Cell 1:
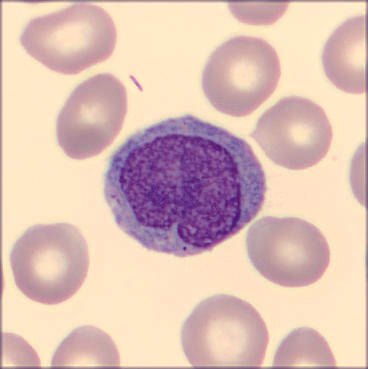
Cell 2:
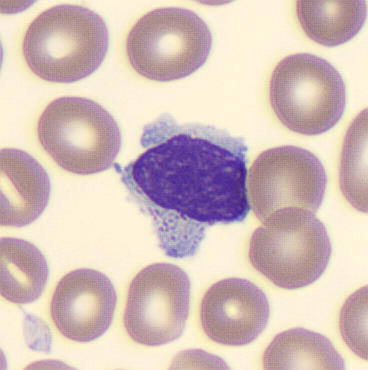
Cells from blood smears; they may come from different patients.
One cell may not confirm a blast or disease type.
Cell 1: monocyte
Cell 2: large granular lymphocyte